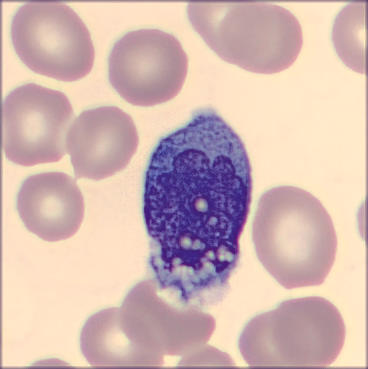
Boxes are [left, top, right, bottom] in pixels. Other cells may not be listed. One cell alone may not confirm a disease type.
Blood smear, cell morphology.
Monocyte: [135, 105, 255, 307]